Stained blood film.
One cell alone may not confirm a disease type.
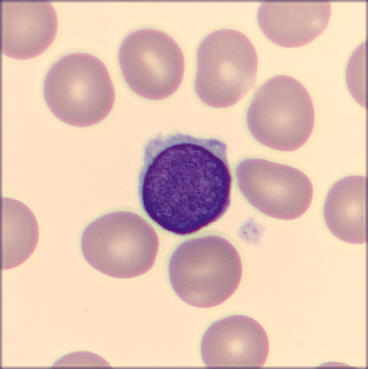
The cell is a lymphocyte.